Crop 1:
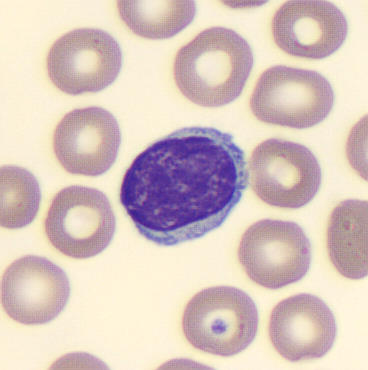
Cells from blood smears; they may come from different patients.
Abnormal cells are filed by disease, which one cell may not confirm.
Chronic lymphocytic leukemia cell.
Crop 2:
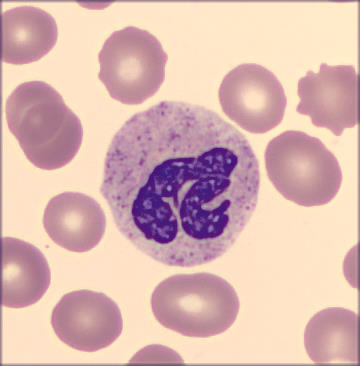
Neutrophil.
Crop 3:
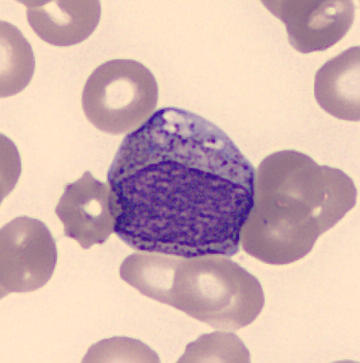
Myelocyte.
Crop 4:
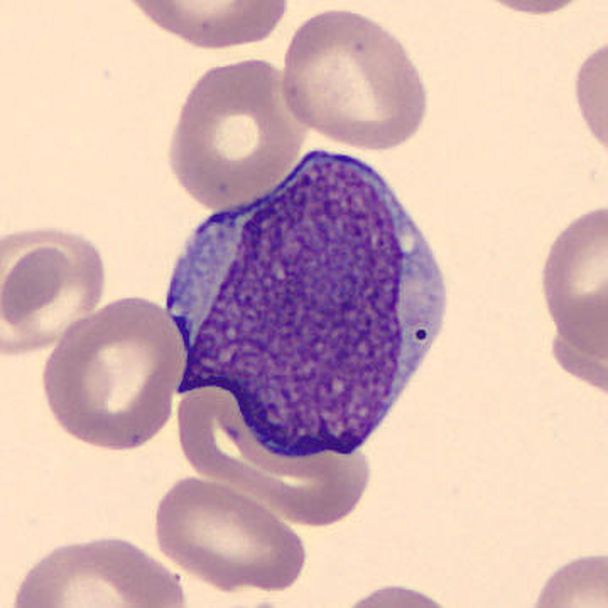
Myeloblast.
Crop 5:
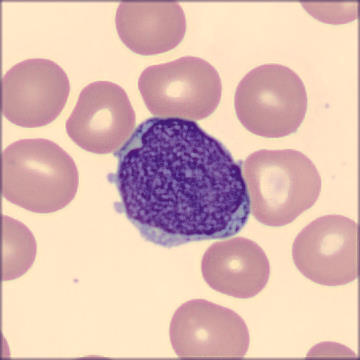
Undifferentiated blast.
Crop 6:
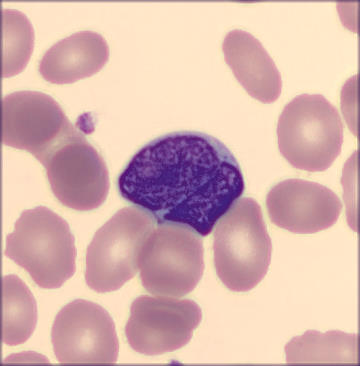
Lymphoblast.